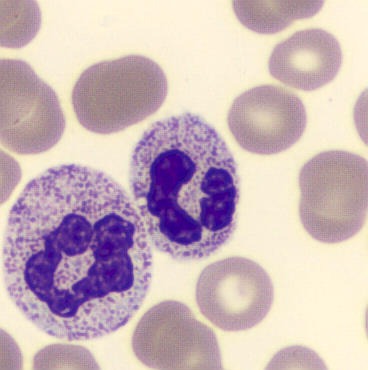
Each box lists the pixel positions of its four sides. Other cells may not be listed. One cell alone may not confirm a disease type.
Microscope photo of a blood film.
Neutrophil: left=0, top=161, right=155, bottom=344
Neutrophil: left=128, top=110, right=243, bottom=263